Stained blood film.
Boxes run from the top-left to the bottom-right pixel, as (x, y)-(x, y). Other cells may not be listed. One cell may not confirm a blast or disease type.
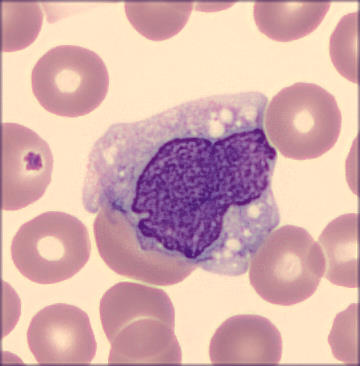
Monocyte: (85, 91)-(280, 284)